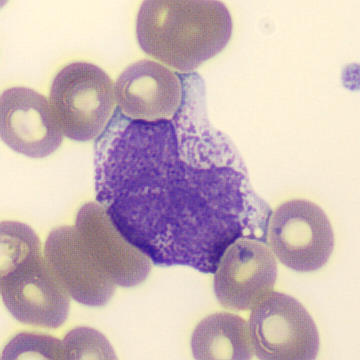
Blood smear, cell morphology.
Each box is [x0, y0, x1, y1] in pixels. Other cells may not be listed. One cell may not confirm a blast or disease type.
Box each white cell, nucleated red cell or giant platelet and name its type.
Acute promyelocytic leukemia (AML-M3) cell: [92, 71, 256, 274]